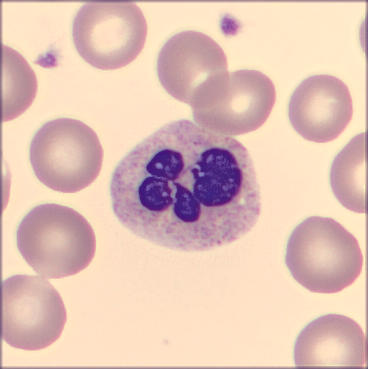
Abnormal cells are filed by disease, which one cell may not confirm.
Blood smear, cell morphology.
Neutrophil.